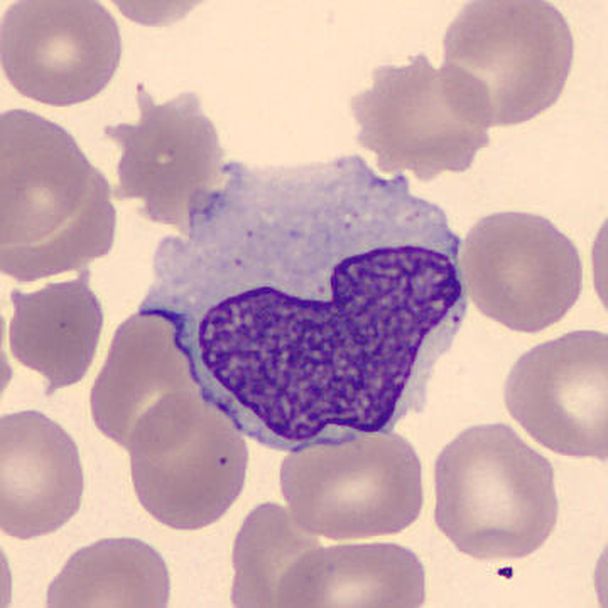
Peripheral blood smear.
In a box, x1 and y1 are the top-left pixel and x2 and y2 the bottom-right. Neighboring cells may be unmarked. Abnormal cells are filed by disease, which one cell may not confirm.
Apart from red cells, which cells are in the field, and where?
Monocyte: x1=147 y1=152 x2=476 y2=456